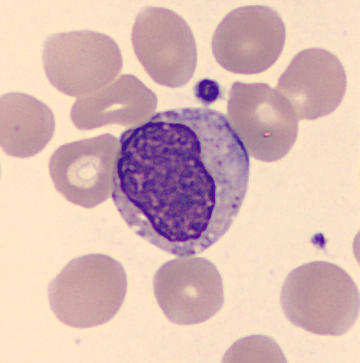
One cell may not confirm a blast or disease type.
Blood smear, cell morphology.
Classified as a myelocyte.